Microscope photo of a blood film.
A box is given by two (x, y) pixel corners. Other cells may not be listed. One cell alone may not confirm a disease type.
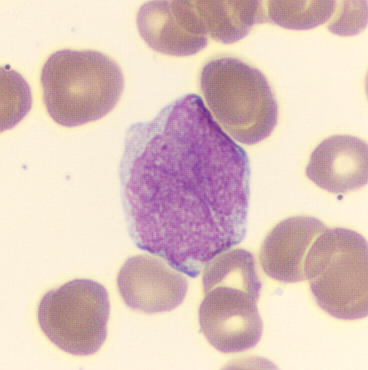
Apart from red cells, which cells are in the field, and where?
Acute promyelocytic leukemia (AML-M3) cell: (114, 89)-(256, 278)